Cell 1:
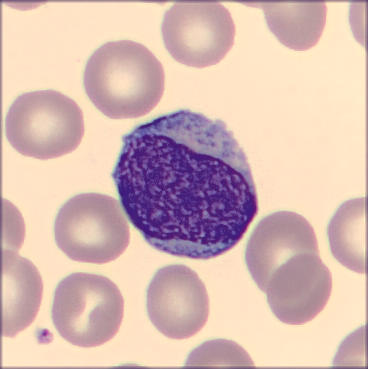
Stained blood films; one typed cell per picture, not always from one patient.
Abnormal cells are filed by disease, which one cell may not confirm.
Large granular lymphocyte.
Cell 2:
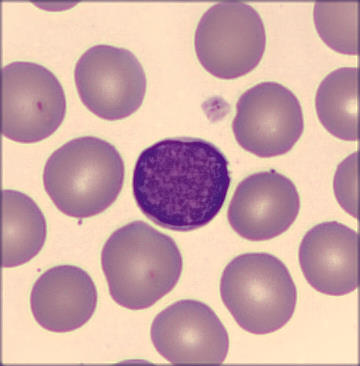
Follicular lymphoma cell.
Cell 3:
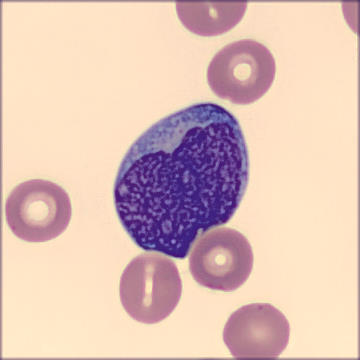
Lymphoblast.